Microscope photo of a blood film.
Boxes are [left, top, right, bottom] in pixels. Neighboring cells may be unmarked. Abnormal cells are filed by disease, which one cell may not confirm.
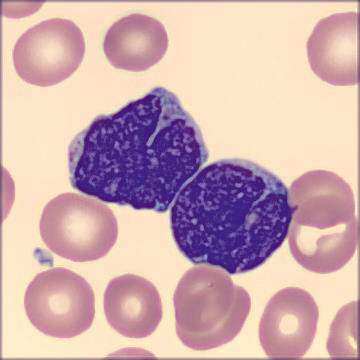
Undifferentiated blast: [66, 85, 208, 215]
Undifferentiated blast: [170, 157, 290, 275]